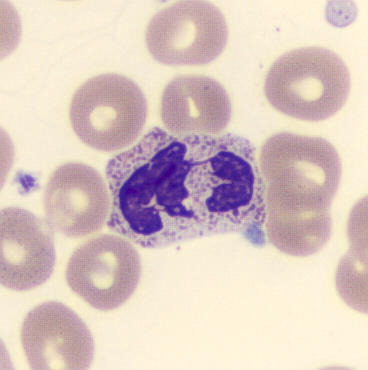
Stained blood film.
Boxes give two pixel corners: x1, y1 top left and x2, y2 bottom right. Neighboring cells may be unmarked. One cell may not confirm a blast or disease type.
Neutrophil: x1=100 y1=124 x2=263 y2=252